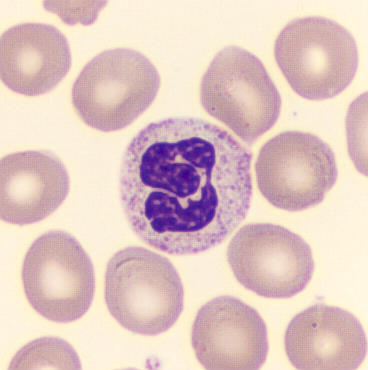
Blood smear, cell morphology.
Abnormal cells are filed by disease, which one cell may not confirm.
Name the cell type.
The cell is a neutrophil.